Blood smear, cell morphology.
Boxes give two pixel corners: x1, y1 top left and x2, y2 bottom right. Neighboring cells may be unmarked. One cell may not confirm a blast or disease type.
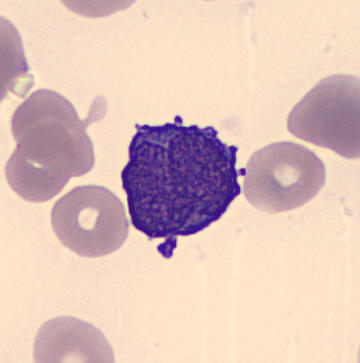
Acute promyelocytic leukemia (AML-M3) cell: x1=121 y1=117 x2=240 y2=240